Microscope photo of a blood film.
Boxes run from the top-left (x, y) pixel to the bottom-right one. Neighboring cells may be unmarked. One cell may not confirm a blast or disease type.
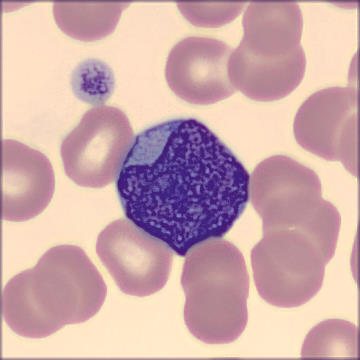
(116, 115) to (250, 256): myeloblast